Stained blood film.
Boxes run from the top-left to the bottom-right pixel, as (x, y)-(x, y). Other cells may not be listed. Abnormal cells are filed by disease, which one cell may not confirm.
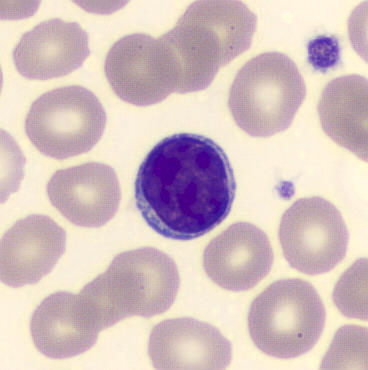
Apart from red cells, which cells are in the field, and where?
Chronic lymphocytic leukemia cell: (131, 129)-(238, 241)